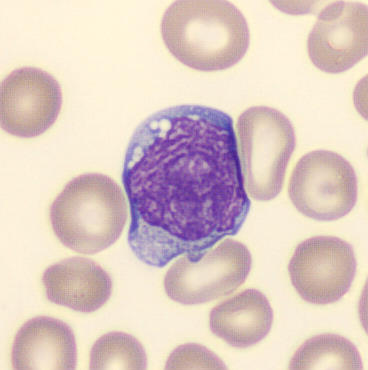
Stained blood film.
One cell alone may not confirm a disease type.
The cell is a hyperbasophilic/activated lymphocyte.